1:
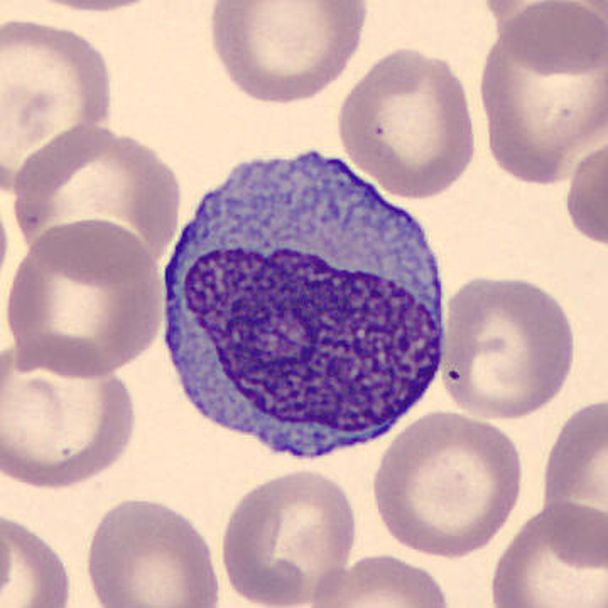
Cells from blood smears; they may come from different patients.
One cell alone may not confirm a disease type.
Monoblast.
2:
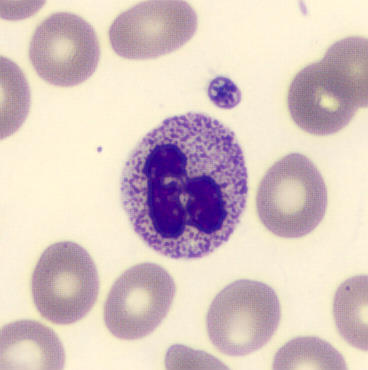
Neutrophil.
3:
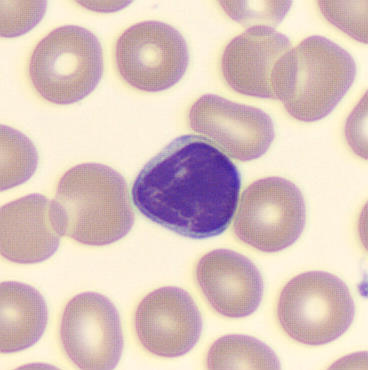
Chronic lymphocytic leukemia cell.
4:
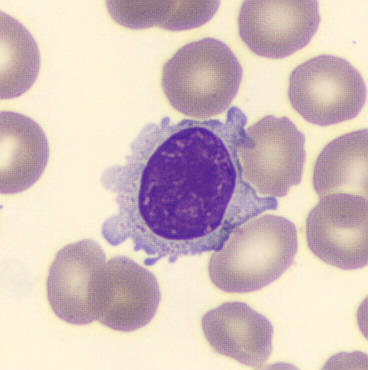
Lymphocyte.